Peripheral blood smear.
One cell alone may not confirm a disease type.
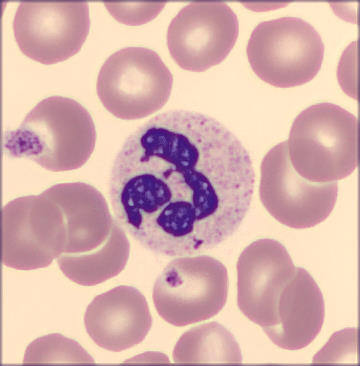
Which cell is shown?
The cell is a neutrophil.